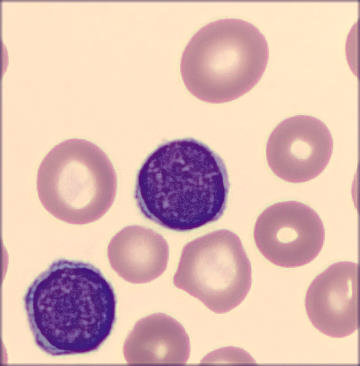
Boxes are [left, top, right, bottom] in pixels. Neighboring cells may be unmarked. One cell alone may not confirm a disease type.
Stained blood film.
Chronic lymphocytic leukemia cell: [22, 255, 118, 358]
Chronic lymphocytic leukemia cell: [133, 136, 230, 233]